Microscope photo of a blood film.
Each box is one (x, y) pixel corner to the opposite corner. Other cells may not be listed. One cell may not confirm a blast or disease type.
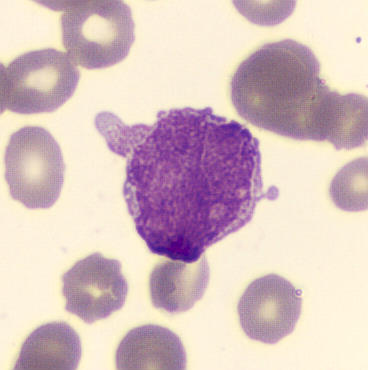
(119, 105) to (264, 261): acute promyelocytic leukemia (AML-M3) cell